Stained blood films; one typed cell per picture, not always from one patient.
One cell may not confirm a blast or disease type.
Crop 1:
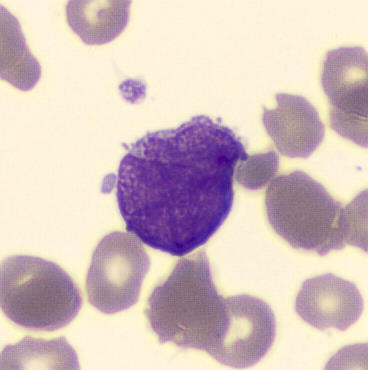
Acute promyelocytic leukemia (AML-M3) cell.
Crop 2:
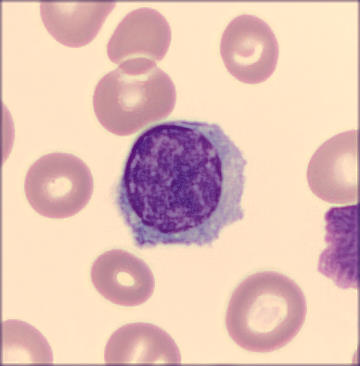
Chronic lymphocytic leukemia cell.